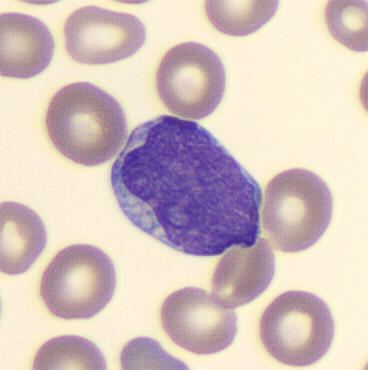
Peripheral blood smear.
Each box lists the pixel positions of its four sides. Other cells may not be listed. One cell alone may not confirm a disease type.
Myeloblast: left=106, top=112, right=266, bottom=260